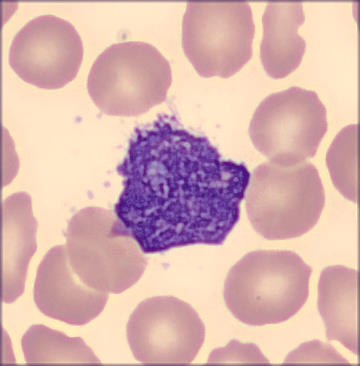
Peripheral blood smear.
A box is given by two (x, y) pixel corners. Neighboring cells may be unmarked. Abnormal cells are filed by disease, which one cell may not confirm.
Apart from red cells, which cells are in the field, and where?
Lysed cell: (113, 106)-(248, 256)